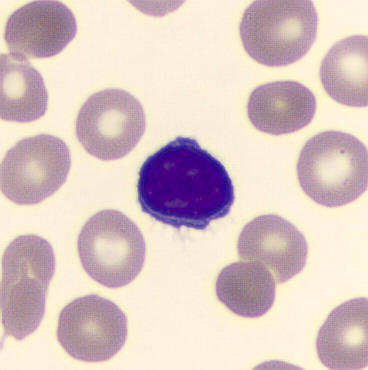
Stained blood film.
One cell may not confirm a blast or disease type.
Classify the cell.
The cell is a lymphocyte.